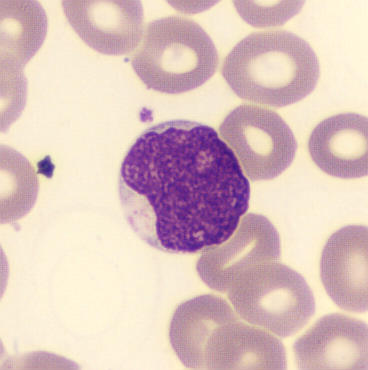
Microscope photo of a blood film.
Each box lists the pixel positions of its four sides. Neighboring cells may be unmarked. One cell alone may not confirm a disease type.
Myeloblast: left=114, top=117, right=251, bottom=257